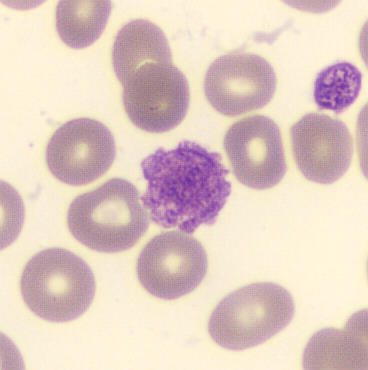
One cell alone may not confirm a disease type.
Stained blood film.
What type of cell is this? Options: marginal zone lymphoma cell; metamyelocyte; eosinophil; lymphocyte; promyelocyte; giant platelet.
Giant platelet.